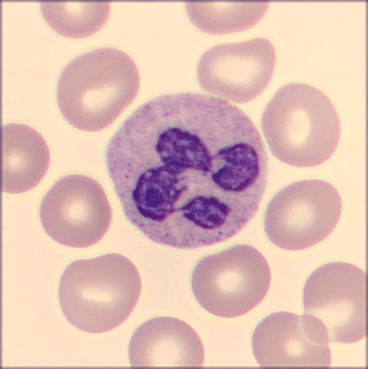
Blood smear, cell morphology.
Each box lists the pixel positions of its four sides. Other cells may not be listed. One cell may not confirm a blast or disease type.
Neutrophil: left=104, top=91, right=270, bottom=250